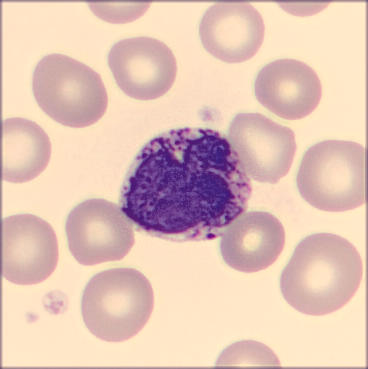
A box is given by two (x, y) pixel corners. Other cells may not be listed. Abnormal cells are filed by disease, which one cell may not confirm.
Blood smear, cell morphology.
(119, 124)-(251, 243): basophil